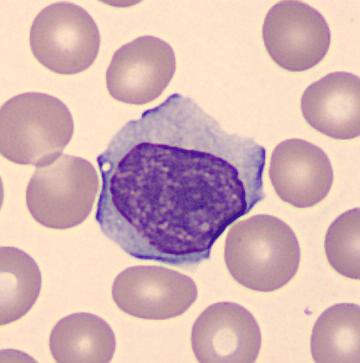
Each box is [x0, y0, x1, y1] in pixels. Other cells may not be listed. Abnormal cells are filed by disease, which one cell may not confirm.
Peripheral blood smear.
Chronic lymphocytic leukemia cell: [93, 94, 260, 269]